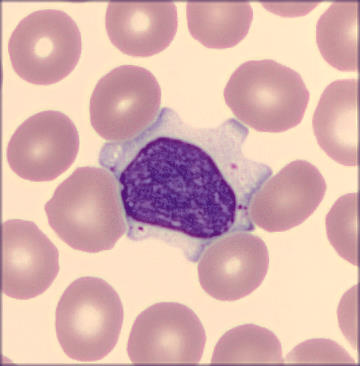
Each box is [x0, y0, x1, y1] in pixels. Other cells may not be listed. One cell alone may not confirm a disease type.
Blood smear, cell morphology.
Large granular lymphocyte: [100, 106, 252, 262]